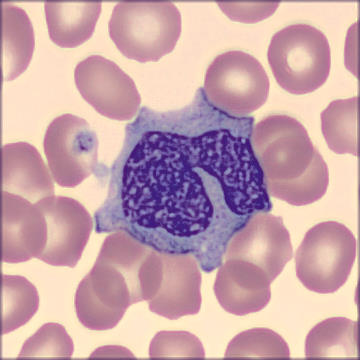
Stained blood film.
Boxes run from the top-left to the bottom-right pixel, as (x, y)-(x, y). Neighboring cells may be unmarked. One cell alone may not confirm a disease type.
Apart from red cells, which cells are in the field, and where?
Monocyte: (95, 92)-(273, 272)